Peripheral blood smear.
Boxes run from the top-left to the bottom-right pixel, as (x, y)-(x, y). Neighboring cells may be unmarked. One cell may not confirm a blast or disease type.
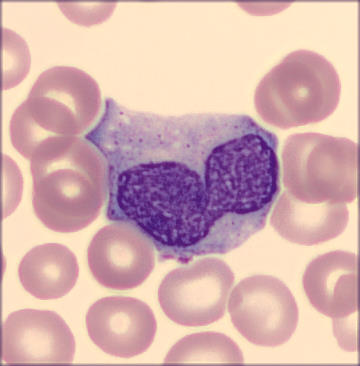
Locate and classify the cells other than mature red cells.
Monocyte: (88, 102)-(285, 264)